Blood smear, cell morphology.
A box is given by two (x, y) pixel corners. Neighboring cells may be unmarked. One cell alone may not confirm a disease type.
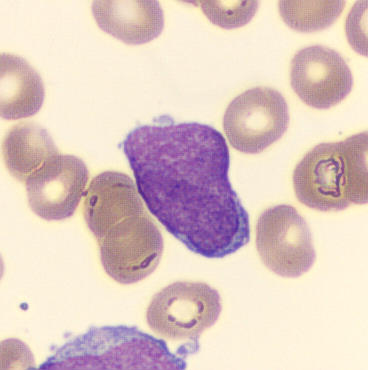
(122, 111)-(254, 261): acute promyelocytic leukemia (AML-M3) cell